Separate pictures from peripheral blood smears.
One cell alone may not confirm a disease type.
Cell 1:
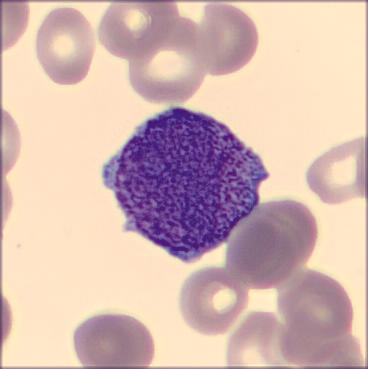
Acute promyelocytic leukemia (AML-M3) cell.
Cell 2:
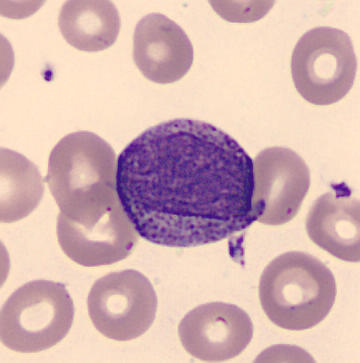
Large granular lymphocyte.